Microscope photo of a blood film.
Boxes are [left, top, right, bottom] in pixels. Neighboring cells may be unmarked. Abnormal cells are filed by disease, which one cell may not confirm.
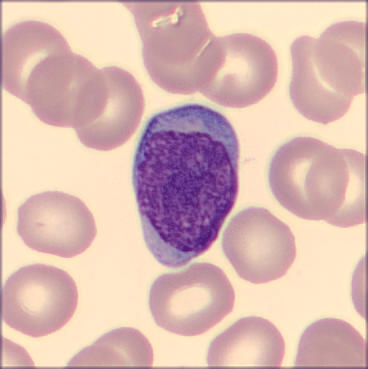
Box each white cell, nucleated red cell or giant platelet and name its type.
Hyperbasophilic/activated lymphocyte: [128, 103, 241, 267]